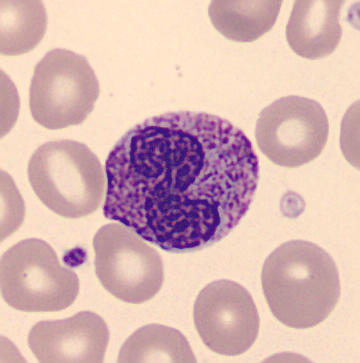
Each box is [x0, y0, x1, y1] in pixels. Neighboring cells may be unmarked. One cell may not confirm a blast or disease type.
Blood smear, cell morphology.
Metamyelocyte: [101, 104, 260, 253]